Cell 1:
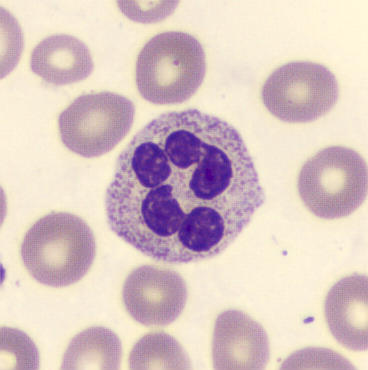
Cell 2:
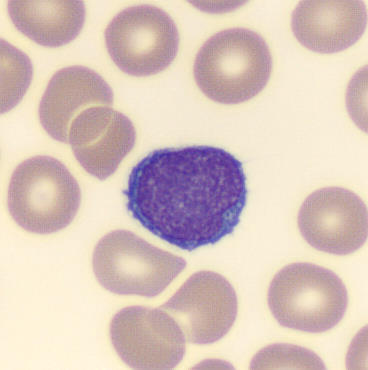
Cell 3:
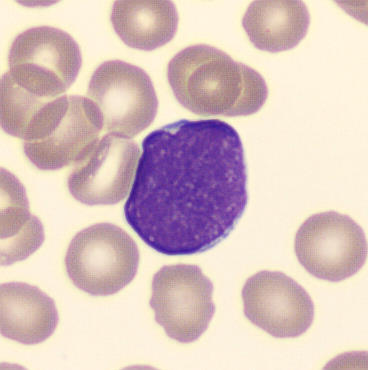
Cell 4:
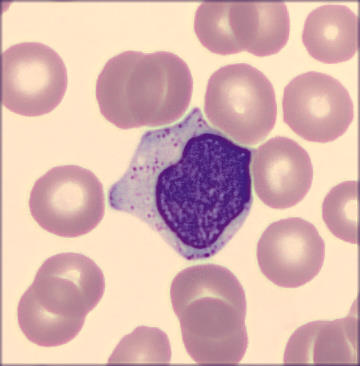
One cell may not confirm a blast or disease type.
Cells from blood smears; they may come from different patients.
Cell 1: neutrophil
Cell 2: hyperbasophilic/activated lymphocyte
Cell 3: mantle cell lymphoma cell
Cell 4: large granular lymphocyte